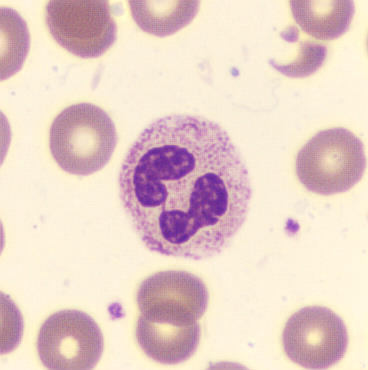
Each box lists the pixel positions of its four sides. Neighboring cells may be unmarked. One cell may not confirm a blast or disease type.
Peripheral blood smear.
Neutrophil: left=115, top=111, right=256, bottom=263